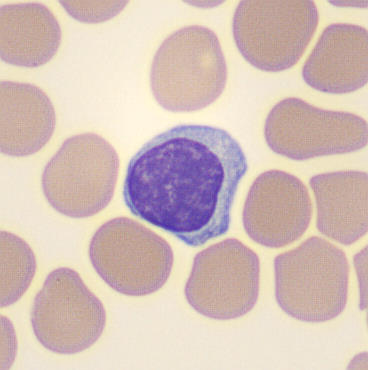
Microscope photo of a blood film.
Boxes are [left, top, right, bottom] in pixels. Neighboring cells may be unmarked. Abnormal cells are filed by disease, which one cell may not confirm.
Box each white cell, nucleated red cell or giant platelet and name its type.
Chronic lymphocytic leukemia cell: [122, 118, 250, 249]